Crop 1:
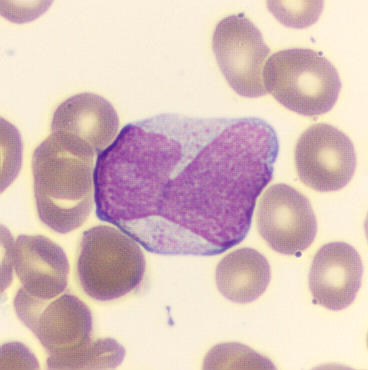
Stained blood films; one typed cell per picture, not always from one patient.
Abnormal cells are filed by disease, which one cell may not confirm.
Acute promyelocytic leukemia (AML-M3) cell.
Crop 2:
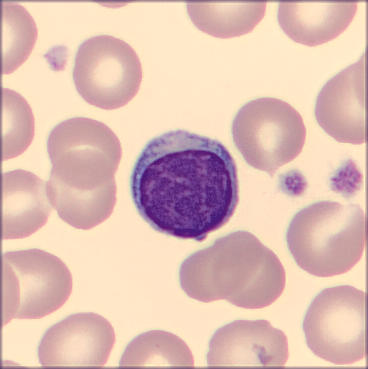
Lymphocyte.